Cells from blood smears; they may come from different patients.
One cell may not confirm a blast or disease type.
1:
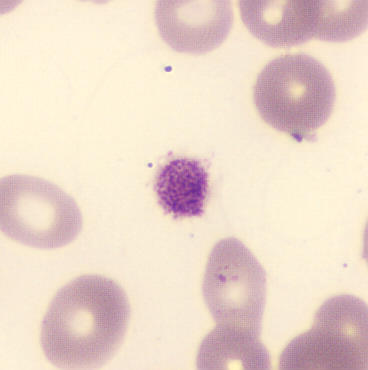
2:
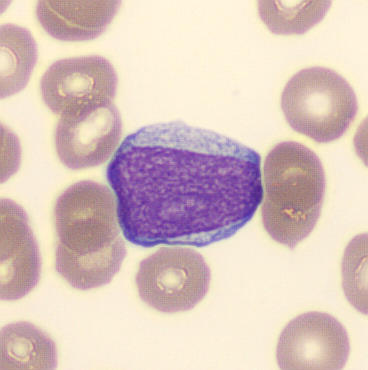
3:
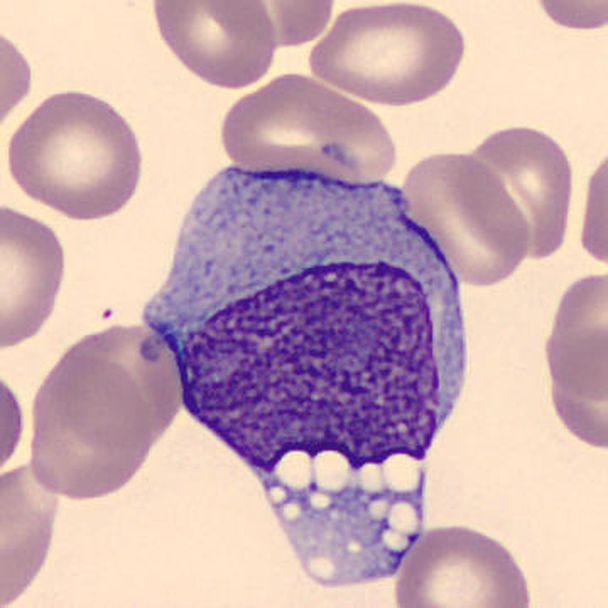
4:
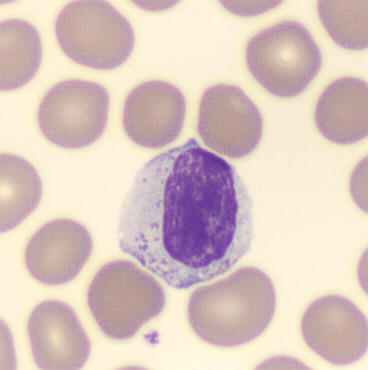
1: giant platelet
2: myeloblast
3: monoblast
4: large granular lymphocyte